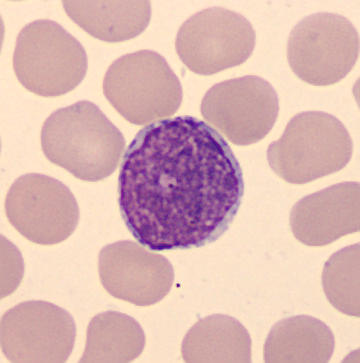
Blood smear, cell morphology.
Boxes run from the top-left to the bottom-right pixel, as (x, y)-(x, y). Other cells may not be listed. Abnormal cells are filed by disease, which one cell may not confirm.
Mantle cell lymphoma cell: (115, 114)-(246, 254)